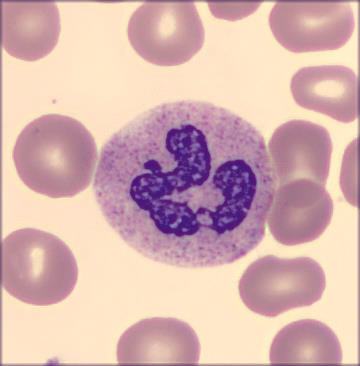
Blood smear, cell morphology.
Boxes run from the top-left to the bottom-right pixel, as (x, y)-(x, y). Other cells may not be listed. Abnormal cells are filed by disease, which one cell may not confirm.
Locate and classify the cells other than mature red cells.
Neutrophil: (92, 97)-(275, 272)